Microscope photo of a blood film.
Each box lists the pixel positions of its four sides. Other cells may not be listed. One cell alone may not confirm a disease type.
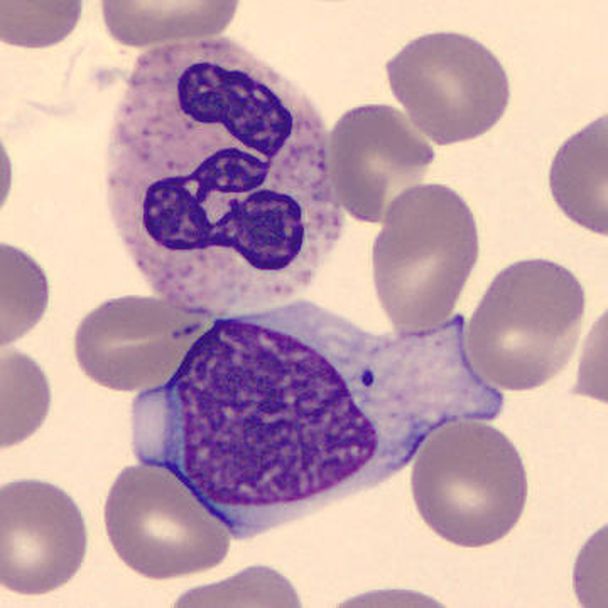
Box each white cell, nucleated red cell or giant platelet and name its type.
Neutrophil: left=102, top=35, right=344, bottom=322
Hyperbasophilic/activated lymphocyte: left=102, top=314, right=418, bottom=546